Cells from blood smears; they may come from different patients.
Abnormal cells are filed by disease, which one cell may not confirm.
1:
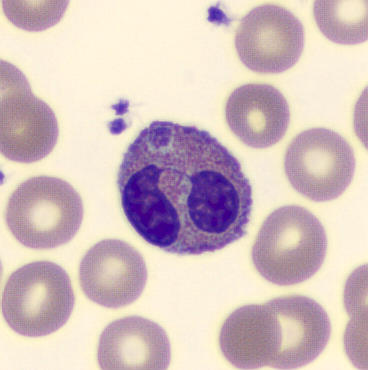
Eosinophil.
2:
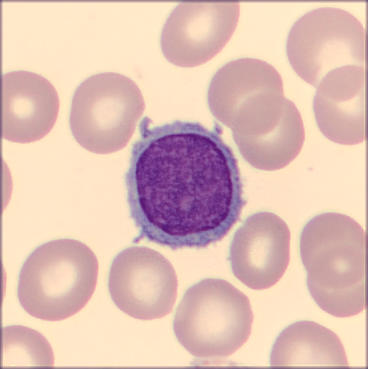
Lymphocyte.